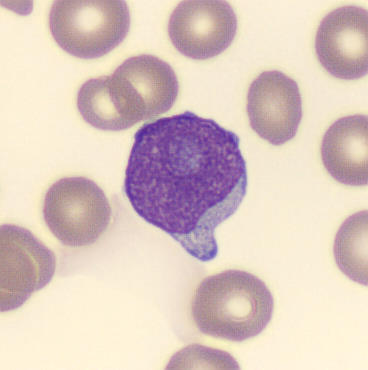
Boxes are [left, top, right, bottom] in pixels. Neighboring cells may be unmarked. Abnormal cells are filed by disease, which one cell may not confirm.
Stained blood film.
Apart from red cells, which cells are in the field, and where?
Undifferentiated blast: [122, 107, 251, 261]